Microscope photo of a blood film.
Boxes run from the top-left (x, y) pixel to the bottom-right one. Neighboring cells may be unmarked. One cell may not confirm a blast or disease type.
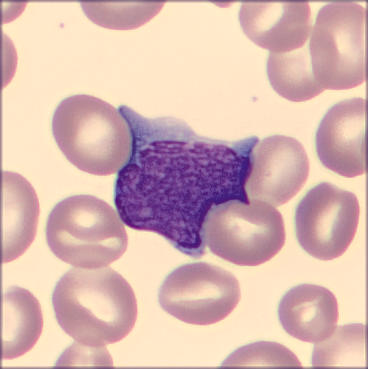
Lymphoblast: (110, 117) to (249, 258)